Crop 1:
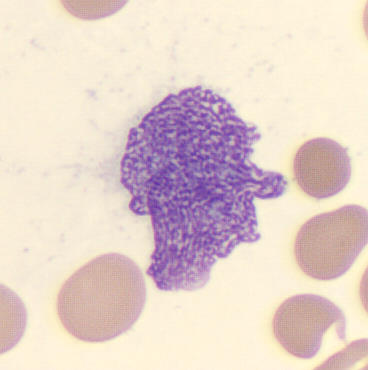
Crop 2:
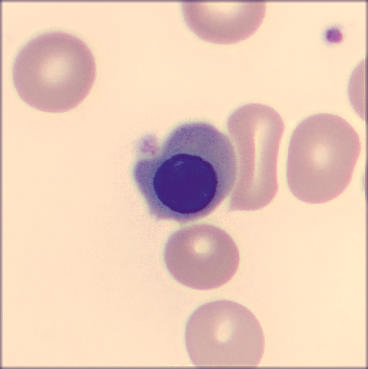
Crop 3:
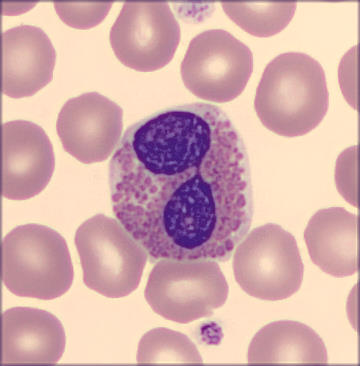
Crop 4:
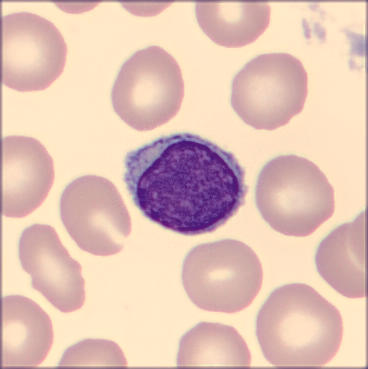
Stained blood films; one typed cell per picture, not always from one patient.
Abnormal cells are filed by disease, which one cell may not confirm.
Crop 1: lysed cell
Crop 2: erythroblast
Crop 3: eosinophil
Crop 4: lymphocyte